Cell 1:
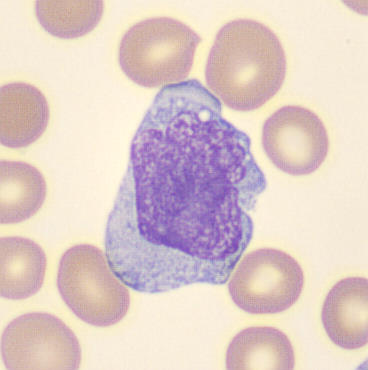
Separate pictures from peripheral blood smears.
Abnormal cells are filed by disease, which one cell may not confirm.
Monocyte.
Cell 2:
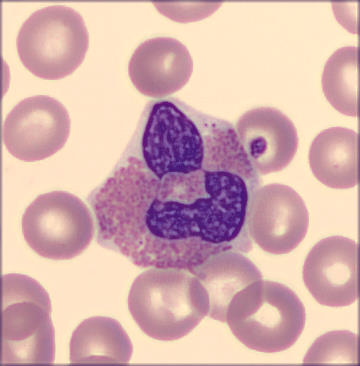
Eosinophil.